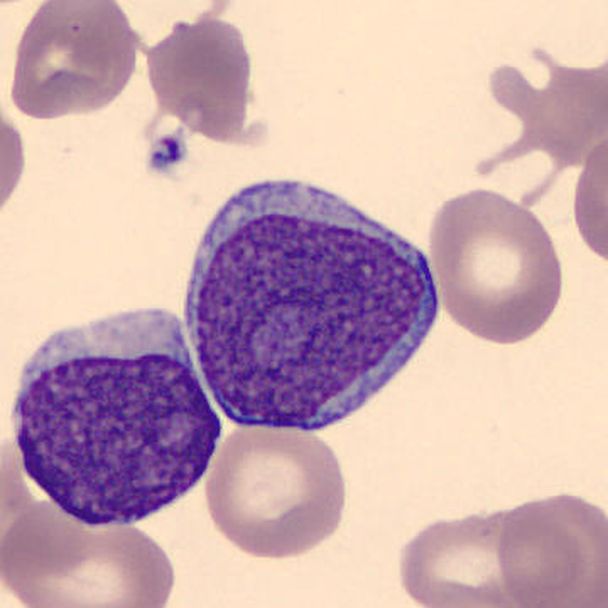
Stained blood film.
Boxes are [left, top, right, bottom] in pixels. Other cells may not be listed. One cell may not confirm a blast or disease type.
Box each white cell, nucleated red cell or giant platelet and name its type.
Lymphocyte: [10, 305, 220, 525]
Myeloblast: [183, 176, 441, 431]